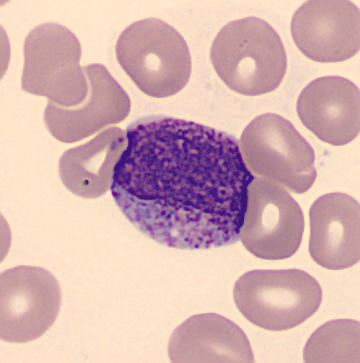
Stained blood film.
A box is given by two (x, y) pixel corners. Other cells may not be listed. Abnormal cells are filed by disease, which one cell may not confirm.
Myelocyte: (107, 114)-(253, 252)